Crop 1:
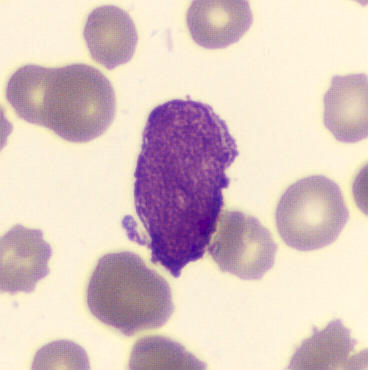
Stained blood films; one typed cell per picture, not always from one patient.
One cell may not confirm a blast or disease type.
Acute promyelocytic leukemia (AML-M3) cell.
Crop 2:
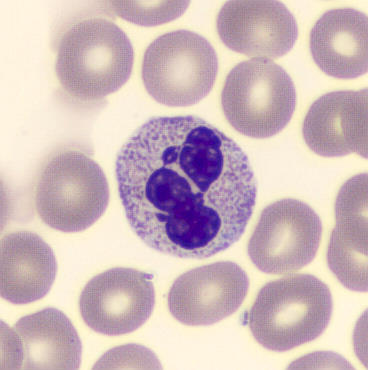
Neutrophil.
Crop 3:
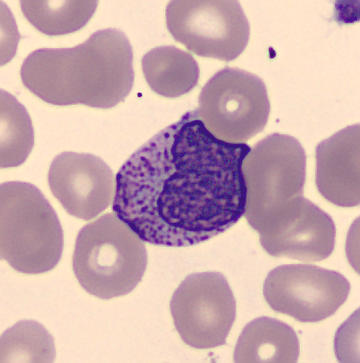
Metamyelocyte.
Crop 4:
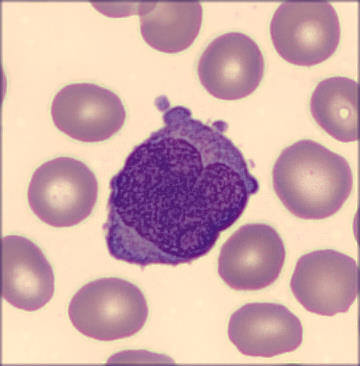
Acute promyelocytic leukemia (AML-M3) cell.
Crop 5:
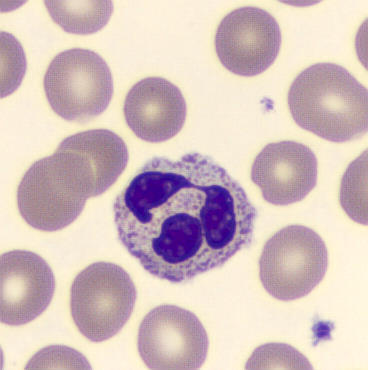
Neutrophil.
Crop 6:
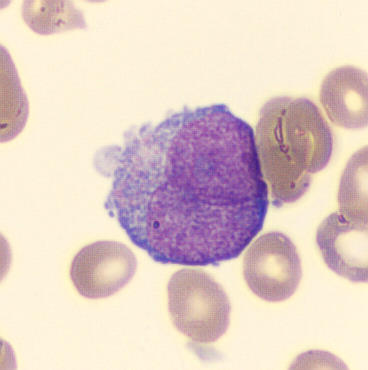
Acute promyelocytic leukemia (AML-M3) cell.